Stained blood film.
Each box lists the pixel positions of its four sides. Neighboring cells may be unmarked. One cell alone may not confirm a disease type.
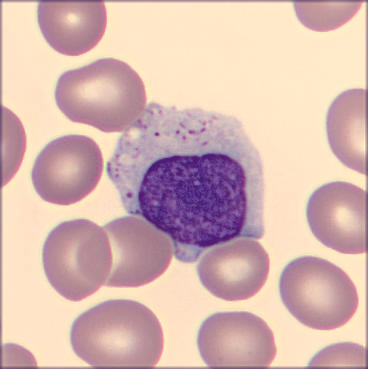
Large granular lymphocyte: left=107, top=102, right=265, bottom=265